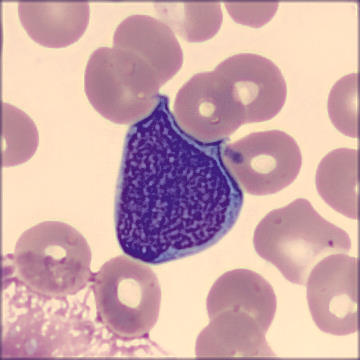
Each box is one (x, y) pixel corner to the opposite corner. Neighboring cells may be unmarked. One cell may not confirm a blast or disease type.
Stained blood film.
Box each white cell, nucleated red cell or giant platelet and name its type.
Undifferentiated blast: (110, 99) to (244, 266)